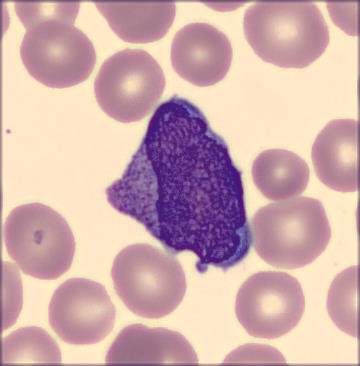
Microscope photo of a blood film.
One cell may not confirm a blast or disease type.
The cell is an acute promyelocytic leukemia (AML-M3) cell.